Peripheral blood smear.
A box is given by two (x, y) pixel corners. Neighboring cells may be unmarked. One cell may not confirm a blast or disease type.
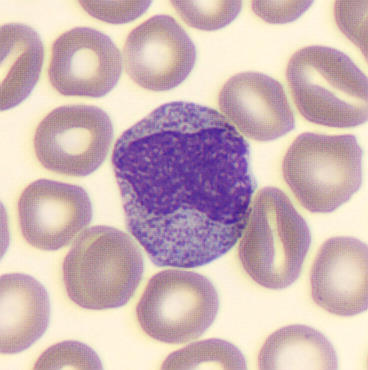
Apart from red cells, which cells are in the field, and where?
Metamyelocyte: (108, 96)-(258, 270)